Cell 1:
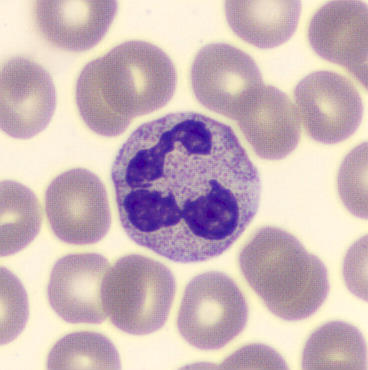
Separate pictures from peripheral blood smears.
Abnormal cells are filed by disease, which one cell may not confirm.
Neutrophil.
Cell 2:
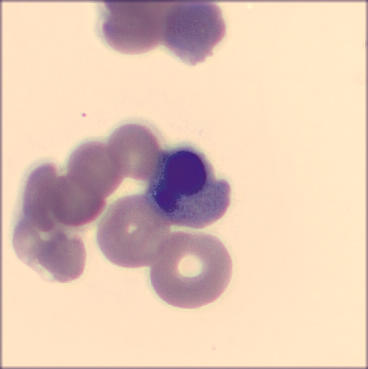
Erythroblast.